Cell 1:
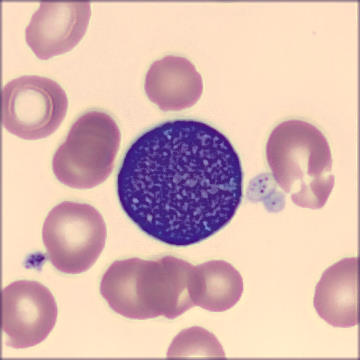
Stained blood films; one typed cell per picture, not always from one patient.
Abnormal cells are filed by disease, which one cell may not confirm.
Acute promyelocytic leukemia (AML-M3) cell.
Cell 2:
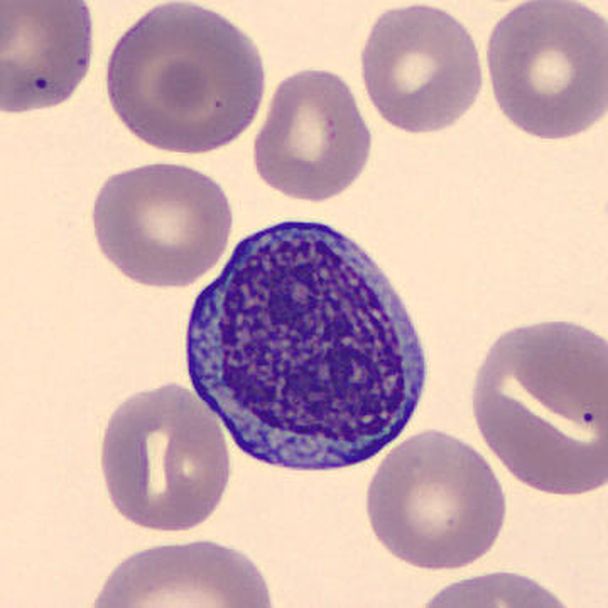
Myeloblast.
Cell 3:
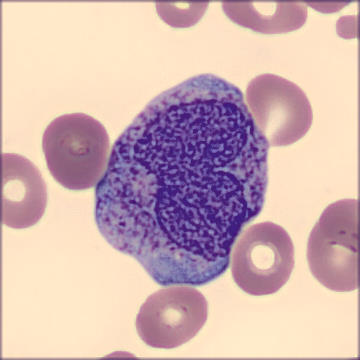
Acute promyelocytic leukemia (AML-M3) cell.
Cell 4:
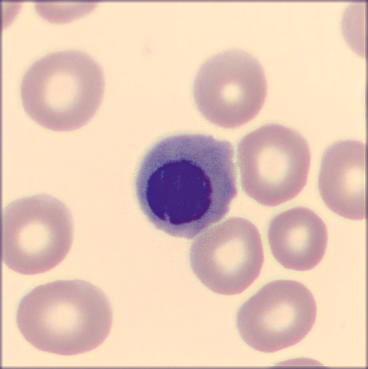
Erythroblast.